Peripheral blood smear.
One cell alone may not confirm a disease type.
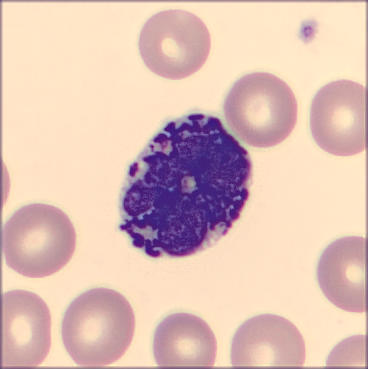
The cell is a basophil.